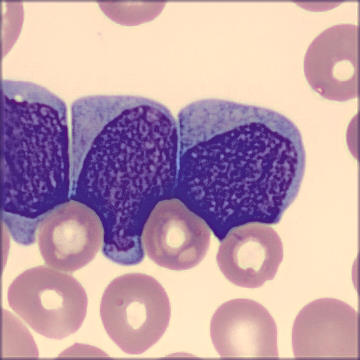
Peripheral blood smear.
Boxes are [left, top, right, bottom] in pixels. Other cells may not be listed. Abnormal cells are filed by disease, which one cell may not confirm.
3 cells are marked: undifferentiated blast (2) and monoblast (1).
[1, 57, 63, 235]: monoblast
[71, 94, 177, 267]: undifferentiated blast
[176, 97, 307, 241]: undifferentiated blast